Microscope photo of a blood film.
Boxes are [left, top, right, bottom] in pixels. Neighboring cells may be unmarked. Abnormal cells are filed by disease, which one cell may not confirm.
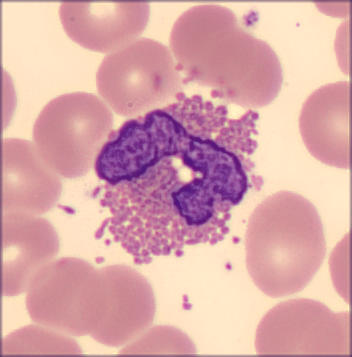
[90, 92, 261, 267]: eosinophil